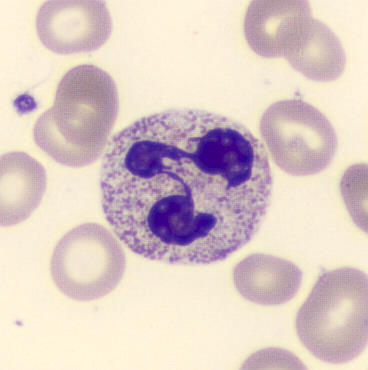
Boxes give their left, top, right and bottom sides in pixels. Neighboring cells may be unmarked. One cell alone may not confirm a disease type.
Stained blood film.
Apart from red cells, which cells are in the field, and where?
Neutrophil: left=95, top=103, right=276, bottom=269